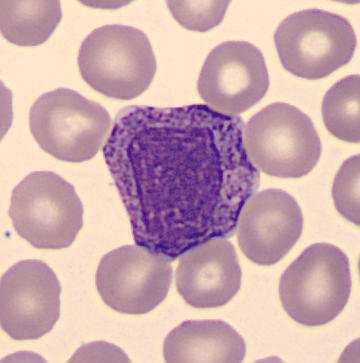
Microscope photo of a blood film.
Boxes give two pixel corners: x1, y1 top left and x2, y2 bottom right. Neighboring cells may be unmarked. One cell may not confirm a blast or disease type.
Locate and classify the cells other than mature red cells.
Myelocyte: x1=102 y1=100 x2=259 y2=260